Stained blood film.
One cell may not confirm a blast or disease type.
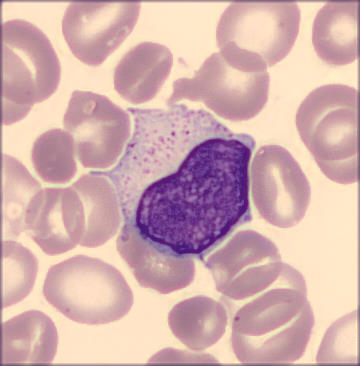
The cell is a large granular lymphocyte.